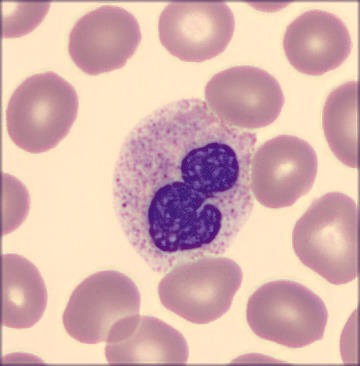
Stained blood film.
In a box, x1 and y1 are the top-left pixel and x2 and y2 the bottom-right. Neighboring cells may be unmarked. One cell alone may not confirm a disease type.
Neutrophil: x1=110 y1=97 x2=257 y2=275